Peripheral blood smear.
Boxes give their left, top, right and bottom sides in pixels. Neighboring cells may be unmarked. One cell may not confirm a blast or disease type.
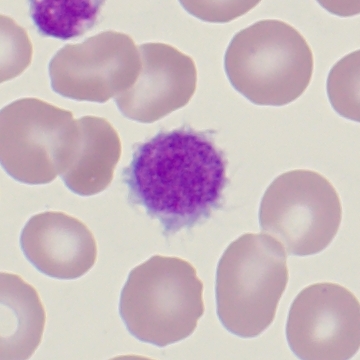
Giant platelet: left=122, top=123, right=229, bottom=235